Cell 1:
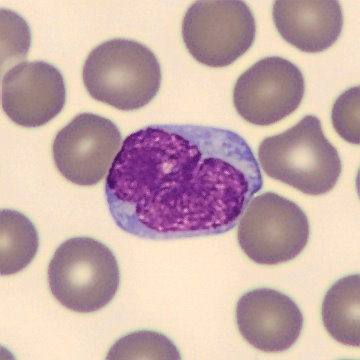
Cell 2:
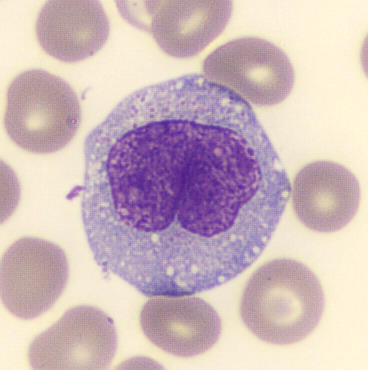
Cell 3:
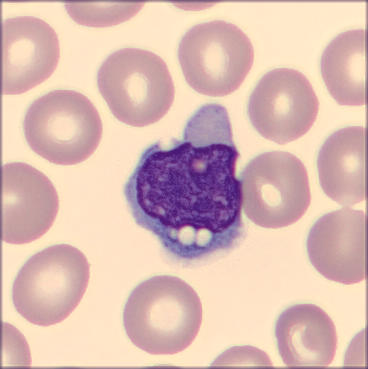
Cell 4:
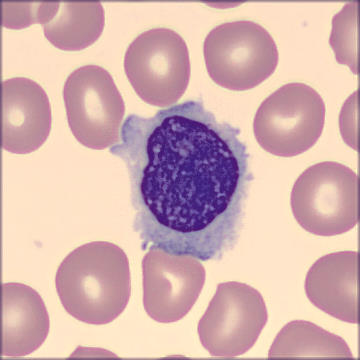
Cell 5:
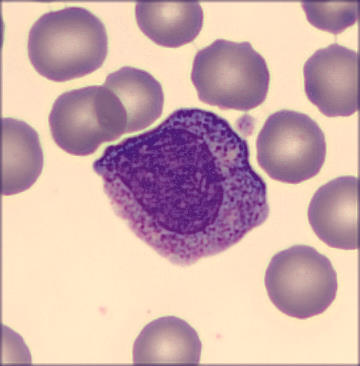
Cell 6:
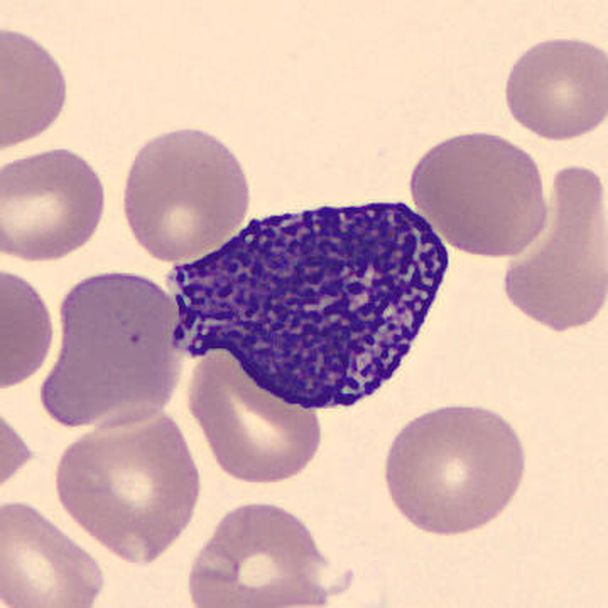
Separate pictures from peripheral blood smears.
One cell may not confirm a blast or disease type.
Cell 1: follicular lymphoma cell
Cell 2: monocyte
Cell 3: chronic lymphocytic leukemia cell
Cell 4: large granular lymphocyte
Cell 5: myelocyte
Cell 6: basophil